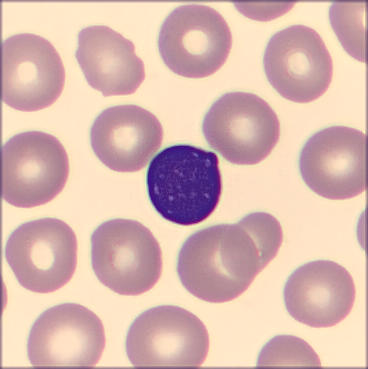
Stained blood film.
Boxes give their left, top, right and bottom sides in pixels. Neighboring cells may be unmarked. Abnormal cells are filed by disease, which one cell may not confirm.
Follicular lymphoma cell: left=143, top=142, right=224, bottom=224